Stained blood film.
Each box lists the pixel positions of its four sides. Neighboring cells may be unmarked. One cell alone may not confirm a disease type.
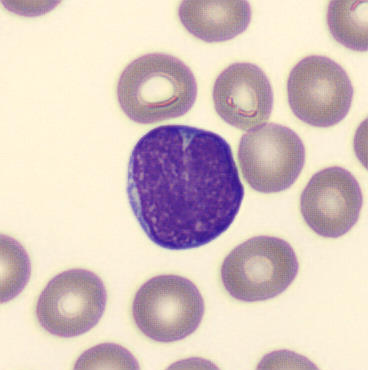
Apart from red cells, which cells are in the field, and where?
Lymphoblast: left=124, top=121, right=246, bottom=254